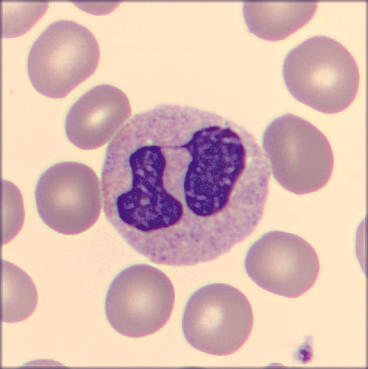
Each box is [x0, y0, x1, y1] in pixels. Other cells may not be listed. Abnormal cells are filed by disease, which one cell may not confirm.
Peripheral blood smear.
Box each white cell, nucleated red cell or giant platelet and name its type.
Neutrophil: [98, 102, 270, 267]